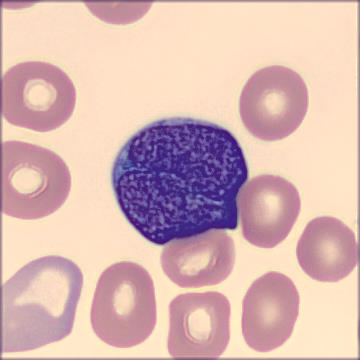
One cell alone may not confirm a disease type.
Microscope photo of a blood film.
Undifferentiated blast.